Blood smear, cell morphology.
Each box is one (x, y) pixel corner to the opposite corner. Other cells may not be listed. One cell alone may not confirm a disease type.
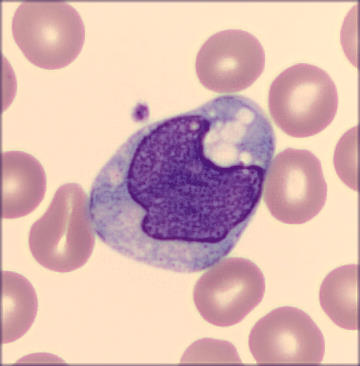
(84, 95) to (276, 275): monocyte